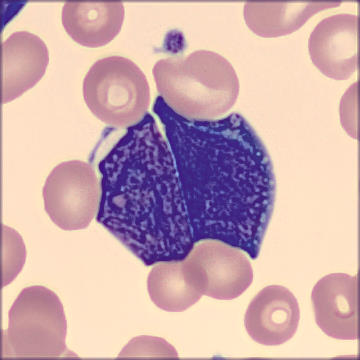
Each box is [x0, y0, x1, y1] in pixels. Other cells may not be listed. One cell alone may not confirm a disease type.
Peripheral blood smear.
[88, 96, 279, 268]: lymphoblast